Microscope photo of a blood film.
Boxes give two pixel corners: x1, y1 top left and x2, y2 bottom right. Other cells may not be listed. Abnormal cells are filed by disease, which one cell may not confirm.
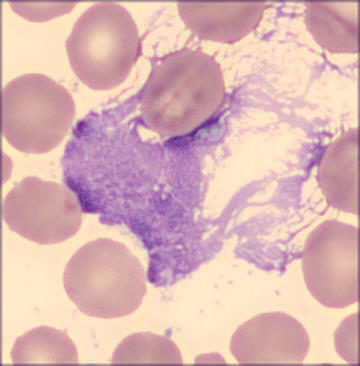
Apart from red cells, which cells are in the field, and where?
Lysed cell: x1=64 y1=53 x2=237 y2=283